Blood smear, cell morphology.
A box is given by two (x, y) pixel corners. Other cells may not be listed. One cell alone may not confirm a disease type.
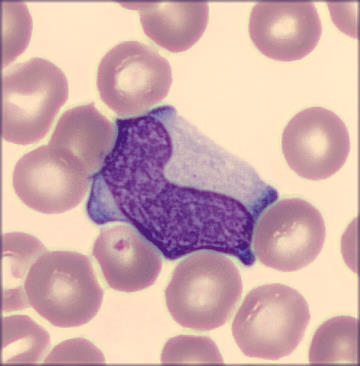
Hyperbasophilic/activated lymphocyte: (83, 102)-(277, 270)